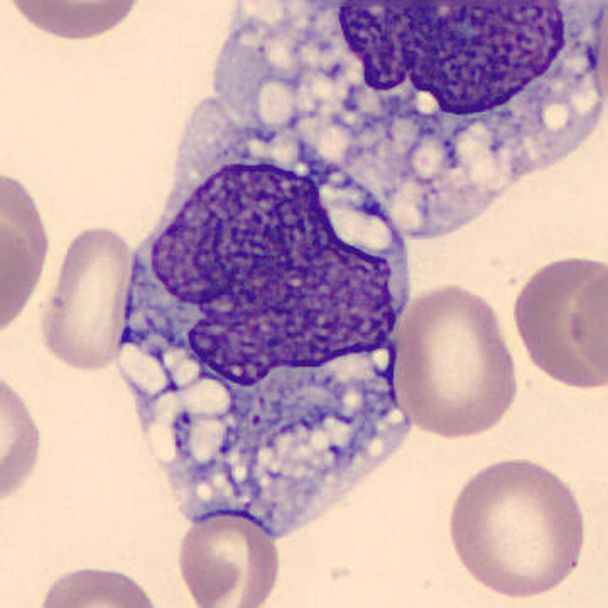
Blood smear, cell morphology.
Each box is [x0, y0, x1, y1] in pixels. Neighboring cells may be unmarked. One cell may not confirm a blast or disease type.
[113, 77, 411, 528]: monocyte
[212, 0, 584, 220]: monocyte